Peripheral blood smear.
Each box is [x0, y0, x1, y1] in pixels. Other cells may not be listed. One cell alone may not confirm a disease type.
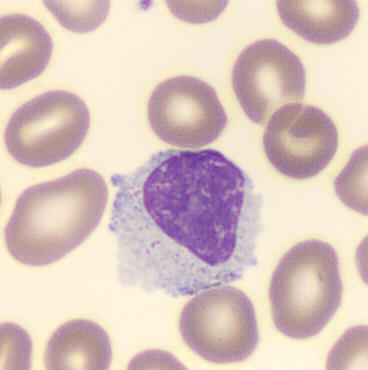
[107, 140, 264, 298]: large granular lymphocyte